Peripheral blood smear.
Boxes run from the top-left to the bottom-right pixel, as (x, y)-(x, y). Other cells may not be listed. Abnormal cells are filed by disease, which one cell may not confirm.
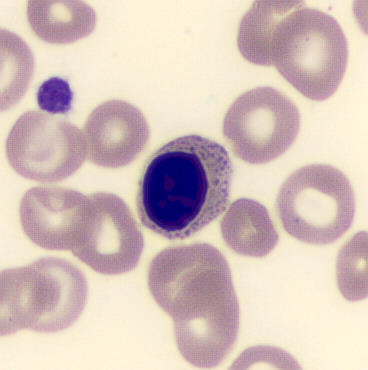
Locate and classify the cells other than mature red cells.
Erythroblast: (137, 133)-(232, 240)